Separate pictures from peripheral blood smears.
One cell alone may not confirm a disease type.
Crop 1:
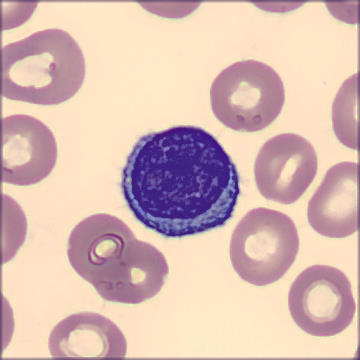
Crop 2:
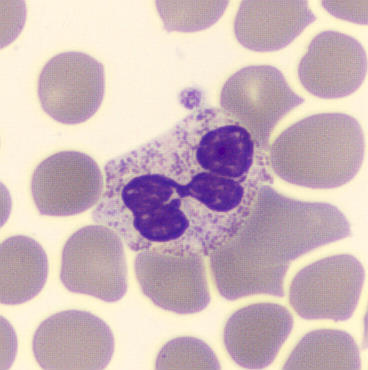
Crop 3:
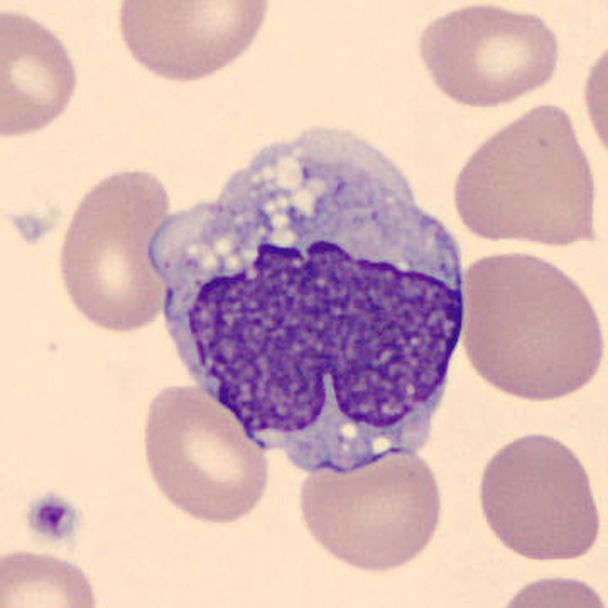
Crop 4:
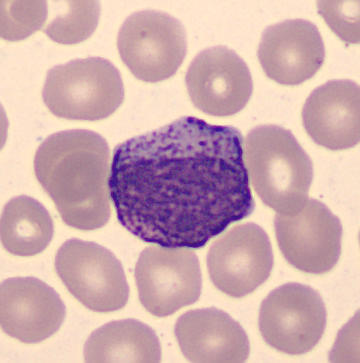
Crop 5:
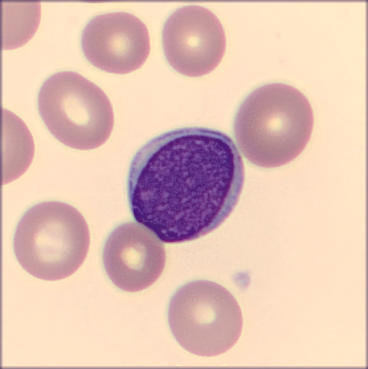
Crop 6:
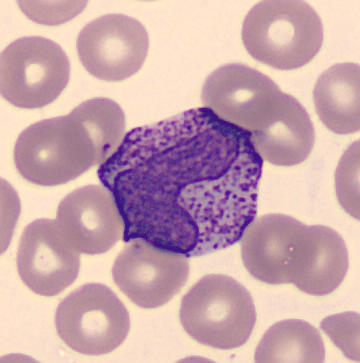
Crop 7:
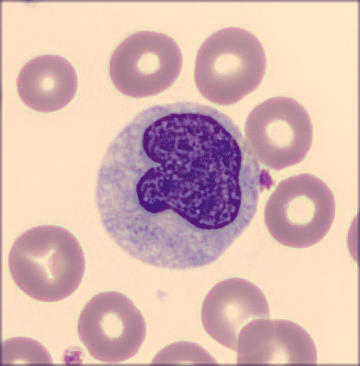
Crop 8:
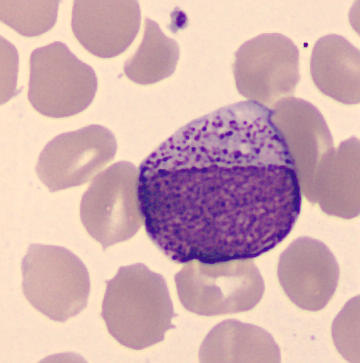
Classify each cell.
Crop 1: mantle cell lymphoma cell
Crop 2: neutrophil
Crop 3: monocyte
Crop 4: myelocyte
Crop 5: lymphoblast
Crop 6: metamyelocyte
Crop 7: monocyte
Crop 8: promyelocyte